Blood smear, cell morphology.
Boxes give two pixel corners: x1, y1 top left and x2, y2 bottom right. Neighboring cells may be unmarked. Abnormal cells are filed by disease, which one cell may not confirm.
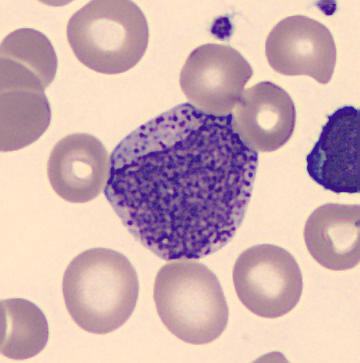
Myelocyte: x1=102 y1=102 x2=259 y2=262